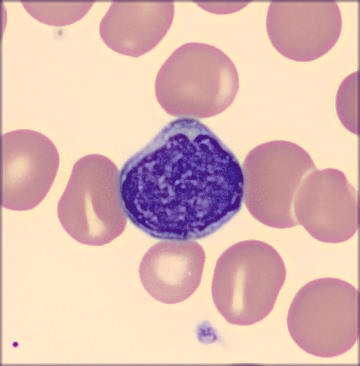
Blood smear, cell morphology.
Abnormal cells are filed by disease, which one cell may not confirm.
The cell is a follicular lymphoma cell.